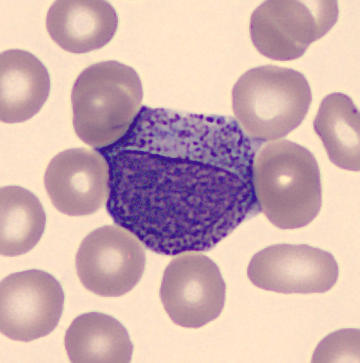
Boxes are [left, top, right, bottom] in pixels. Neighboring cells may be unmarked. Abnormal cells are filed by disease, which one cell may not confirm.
Stained blood film.
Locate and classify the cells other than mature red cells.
Myelocyte: [94, 102, 261, 257]